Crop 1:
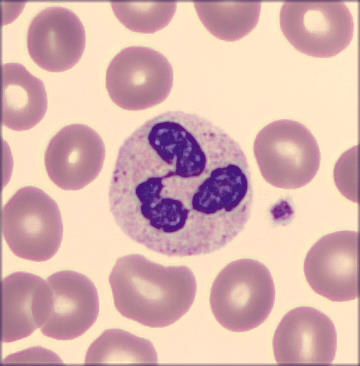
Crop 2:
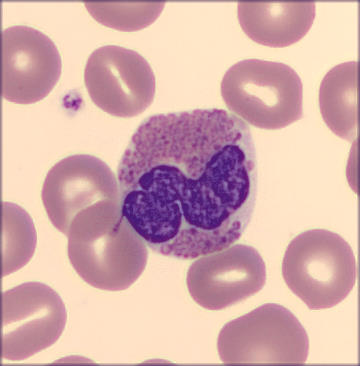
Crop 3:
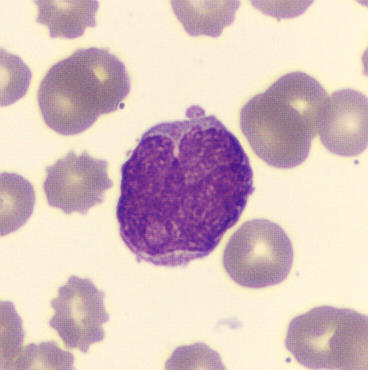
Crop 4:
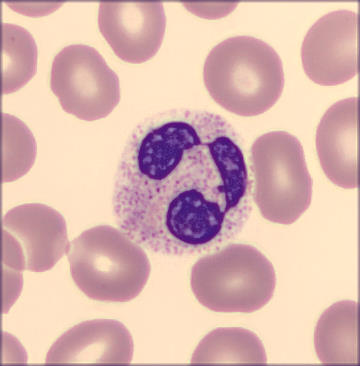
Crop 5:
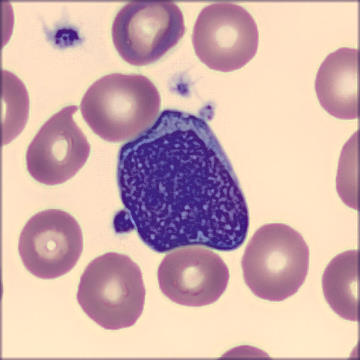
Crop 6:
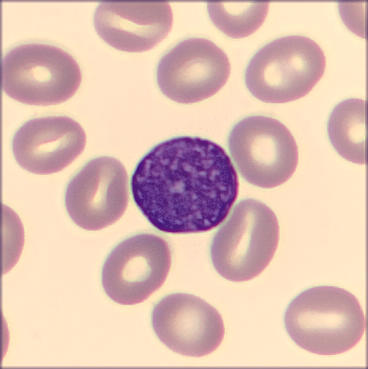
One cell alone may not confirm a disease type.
Separate pictures from peripheral blood smears.
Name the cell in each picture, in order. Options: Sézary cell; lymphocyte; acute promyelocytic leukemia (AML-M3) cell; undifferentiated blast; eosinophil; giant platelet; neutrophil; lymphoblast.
Crop 1: neutrophil
Crop 2: eosinophil
Crop 3: acute promyelocytic leukemia (AML-M3) cell
Crop 4: neutrophil
Crop 5: undifferentiated blast
Crop 6: lymphoblast